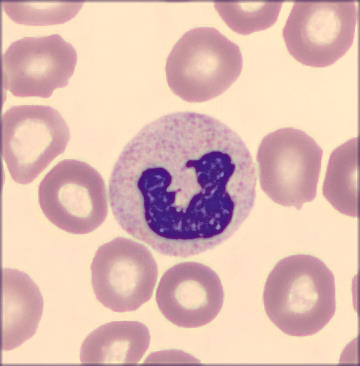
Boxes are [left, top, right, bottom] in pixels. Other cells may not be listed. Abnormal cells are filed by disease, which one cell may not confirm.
Peripheral blood smear.
Neutrophil: [107, 109, 256, 259]